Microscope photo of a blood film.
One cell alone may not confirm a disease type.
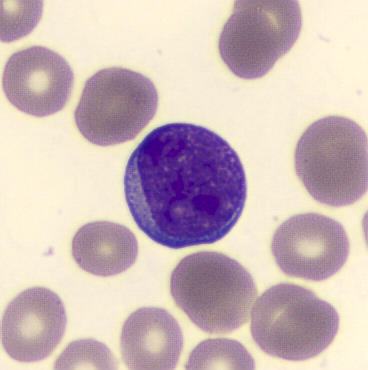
Myeloblast.